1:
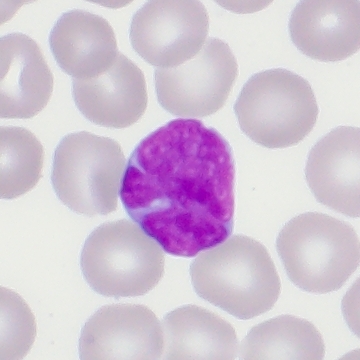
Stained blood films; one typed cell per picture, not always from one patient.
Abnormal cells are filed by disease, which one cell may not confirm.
Follicular lymphoma cell.
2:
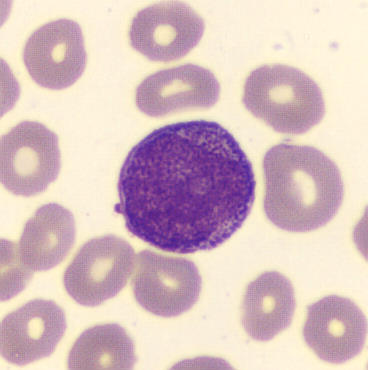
Acute promyelocytic leukemia (AML-M3) cell.
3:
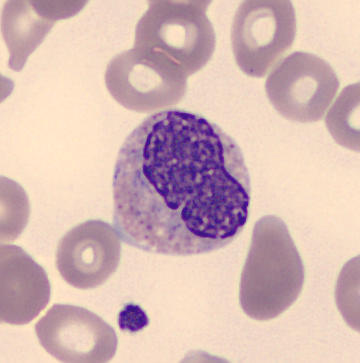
Metamyelocyte.
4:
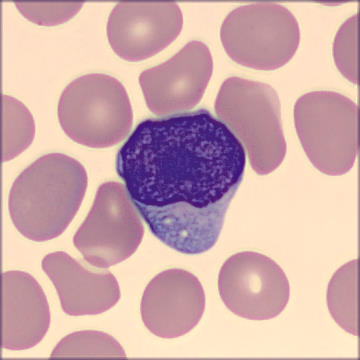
Chronic lymphocytic leukemia cell.